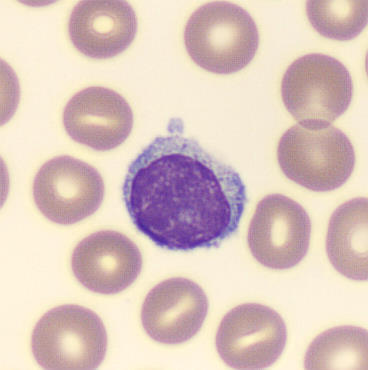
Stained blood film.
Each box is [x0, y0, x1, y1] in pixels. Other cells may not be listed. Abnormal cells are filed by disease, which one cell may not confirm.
[121, 131, 249, 254]: large granular lymphocyte